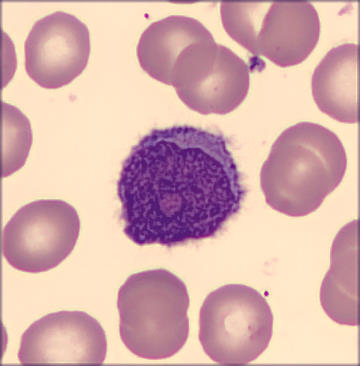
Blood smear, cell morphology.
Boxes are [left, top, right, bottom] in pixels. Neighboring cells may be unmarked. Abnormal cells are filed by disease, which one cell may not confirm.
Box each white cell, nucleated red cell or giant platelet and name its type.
Mantle cell lymphoma cell: [114, 122, 246, 249]